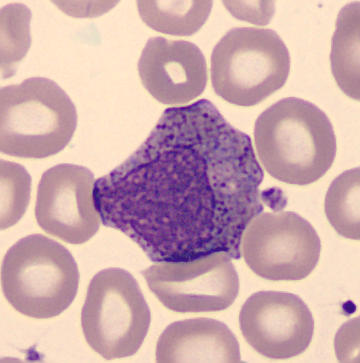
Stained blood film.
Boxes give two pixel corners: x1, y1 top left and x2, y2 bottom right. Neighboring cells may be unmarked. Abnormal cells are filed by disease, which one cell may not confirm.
Promyelocyte: x1=89 y1=99 x2=265 y2=272